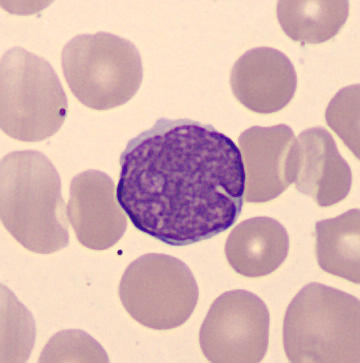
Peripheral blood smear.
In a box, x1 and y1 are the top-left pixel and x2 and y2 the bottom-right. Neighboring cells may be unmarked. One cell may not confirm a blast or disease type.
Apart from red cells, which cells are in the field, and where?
Mantle cell lymphoma cell: x1=115 y1=116 x2=247 y2=247